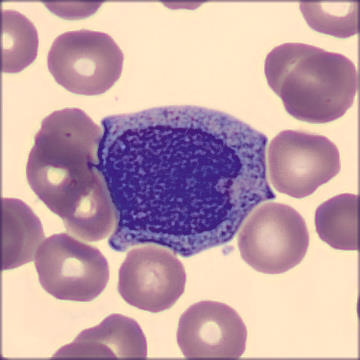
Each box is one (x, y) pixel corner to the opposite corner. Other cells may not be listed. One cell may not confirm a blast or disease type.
Microscope photo of a blood film.
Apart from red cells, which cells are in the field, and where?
Acute promyelocytic leukemia (AML-M3) cell: (96, 102) to (273, 258)